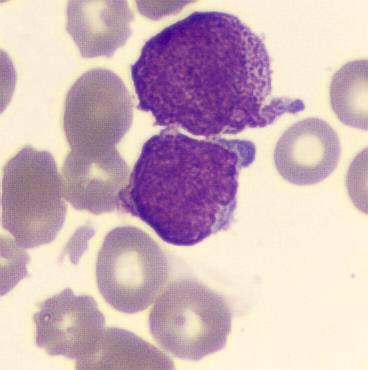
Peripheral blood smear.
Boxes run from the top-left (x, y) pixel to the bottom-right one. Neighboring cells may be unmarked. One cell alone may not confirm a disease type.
(122, 127) to (252, 248): acute promyelocytic leukemia (AML-M3) cell
(131, 9) to (276, 140): acute promyelocytic leukemia (AML-M3) cell